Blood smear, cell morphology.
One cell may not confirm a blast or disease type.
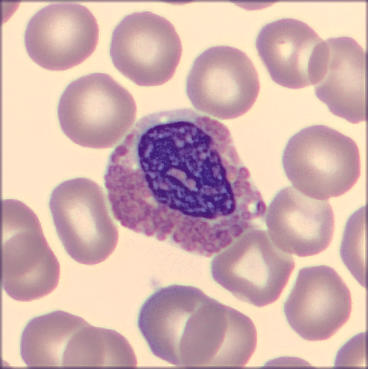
Eosinophil.